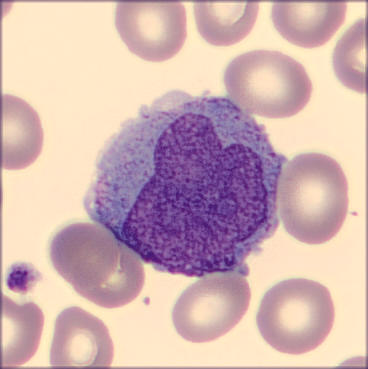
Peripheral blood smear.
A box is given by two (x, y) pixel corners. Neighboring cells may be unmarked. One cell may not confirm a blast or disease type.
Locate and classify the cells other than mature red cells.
Monoblast: (84, 87)-(288, 282)